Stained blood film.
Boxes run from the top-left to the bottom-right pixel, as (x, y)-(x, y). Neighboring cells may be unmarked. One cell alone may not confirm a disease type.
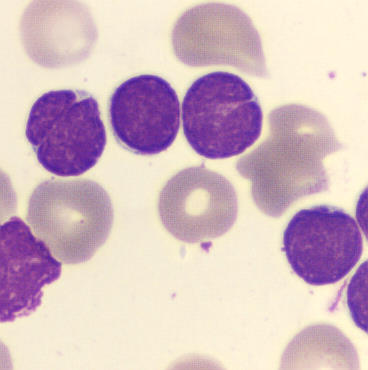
4 cells are marked: follicular lymphoma cell (4).
Follicular lymphoma cell: (23, 85)-(107, 177)
Follicular lymphoma cell: (106, 71)-(181, 156)
Follicular lymphoma cell: (179, 68)-(263, 160)
Follicular lymphoma cell: (280, 203)-(363, 285)